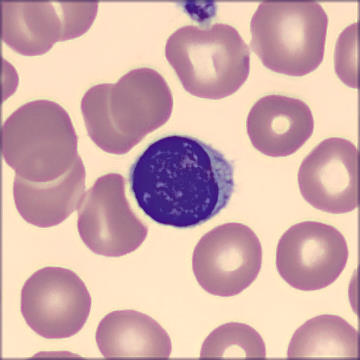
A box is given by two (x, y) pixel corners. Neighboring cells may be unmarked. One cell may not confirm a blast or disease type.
Microscope photo of a blood film.
(128, 131)-(236, 229): chronic lymphocytic leukemia cell